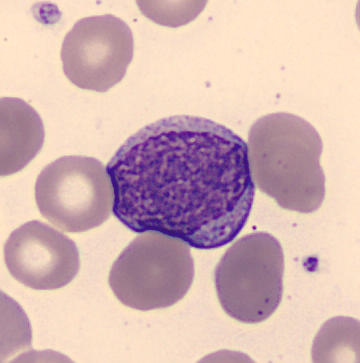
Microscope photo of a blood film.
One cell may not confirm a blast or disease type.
This is a myelocyte.